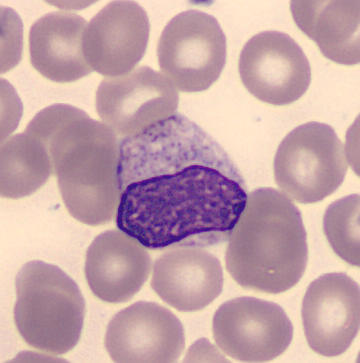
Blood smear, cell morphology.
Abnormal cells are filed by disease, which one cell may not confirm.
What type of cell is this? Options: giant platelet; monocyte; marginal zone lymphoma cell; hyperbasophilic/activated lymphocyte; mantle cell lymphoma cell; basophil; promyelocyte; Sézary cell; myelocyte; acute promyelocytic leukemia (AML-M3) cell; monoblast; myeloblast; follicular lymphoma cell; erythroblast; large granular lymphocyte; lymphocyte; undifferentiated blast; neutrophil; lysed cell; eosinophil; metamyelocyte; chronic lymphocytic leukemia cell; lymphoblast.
This is a metamyelocyte.